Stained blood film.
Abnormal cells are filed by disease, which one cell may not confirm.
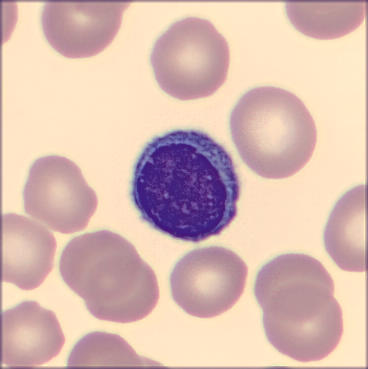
This is a lymphocyte.